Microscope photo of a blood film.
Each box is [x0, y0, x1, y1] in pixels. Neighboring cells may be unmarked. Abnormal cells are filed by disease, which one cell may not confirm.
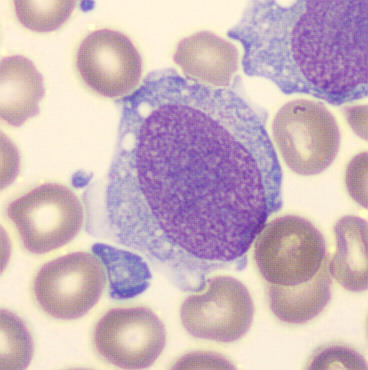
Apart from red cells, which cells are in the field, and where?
Monoblast: [100, 59, 287, 293]
Monoblast: [222, 0, 358, 101]